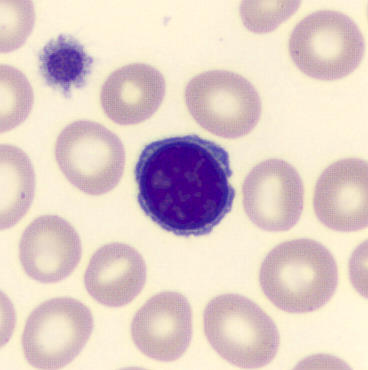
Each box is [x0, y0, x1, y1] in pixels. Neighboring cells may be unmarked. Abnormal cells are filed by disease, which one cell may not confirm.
Blood smear, cell morphology.
Lymphocyte: [132, 131, 236, 239]